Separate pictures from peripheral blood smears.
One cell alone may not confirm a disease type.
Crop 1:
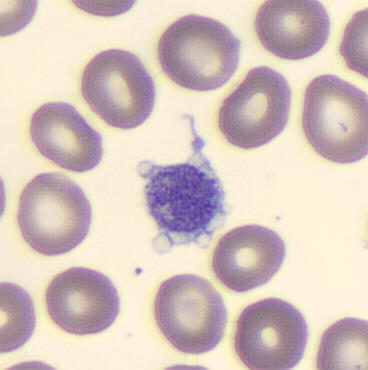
Giant platelet.
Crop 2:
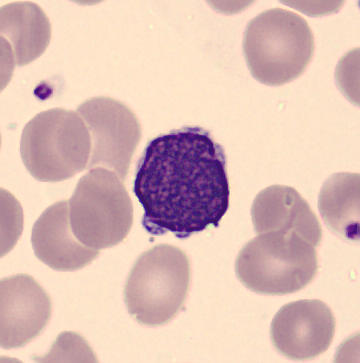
Sézary cell.